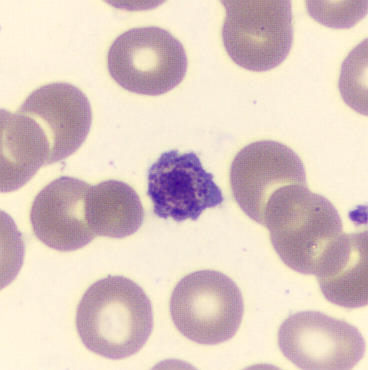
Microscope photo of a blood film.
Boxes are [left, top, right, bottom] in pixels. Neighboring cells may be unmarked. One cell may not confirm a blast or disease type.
Giant platelet: [145, 145, 223, 223]